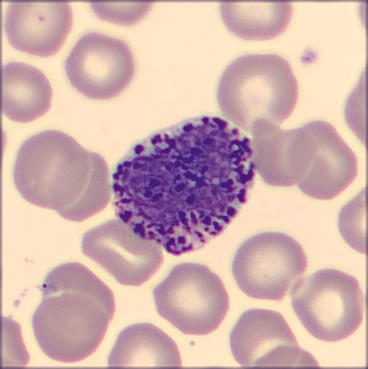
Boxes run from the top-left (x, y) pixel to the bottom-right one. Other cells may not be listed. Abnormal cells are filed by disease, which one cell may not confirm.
Peripheral blood smear.
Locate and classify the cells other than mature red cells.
Basophil: (107, 113) to (254, 257)